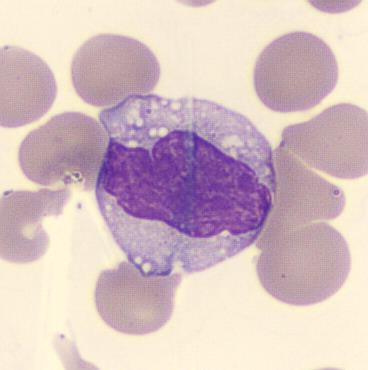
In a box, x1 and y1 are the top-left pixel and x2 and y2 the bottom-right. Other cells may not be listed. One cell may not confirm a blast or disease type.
Blood smear, cell morphology.
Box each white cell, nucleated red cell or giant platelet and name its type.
Monocyte: x1=91 y1=88 x2=273 y2=278